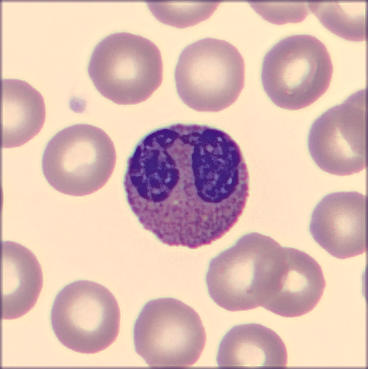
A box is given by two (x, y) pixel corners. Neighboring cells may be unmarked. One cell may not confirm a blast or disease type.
Stained blood film.
Eosinophil: (122, 120)-(250, 250)